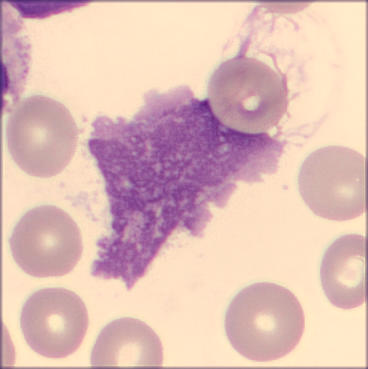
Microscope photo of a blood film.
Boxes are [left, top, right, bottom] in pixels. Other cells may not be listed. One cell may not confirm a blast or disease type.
[86, 87, 267, 291]: lysed cell